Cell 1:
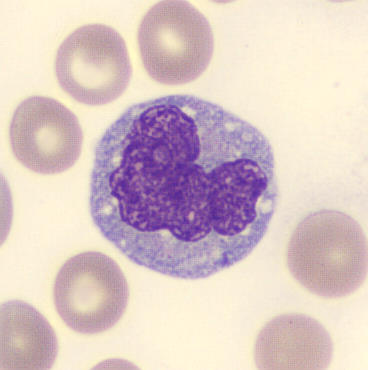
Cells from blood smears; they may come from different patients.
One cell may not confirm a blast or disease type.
Monocyte.
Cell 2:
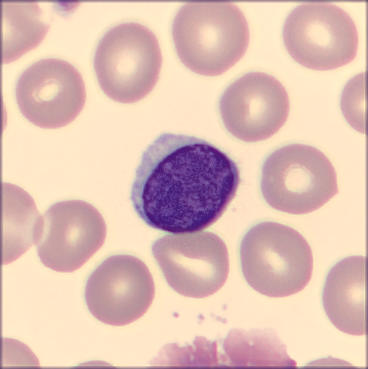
Chronic lymphocytic leukemia cell.